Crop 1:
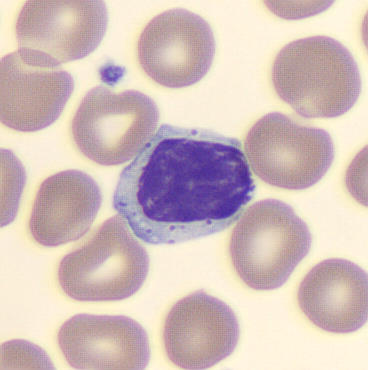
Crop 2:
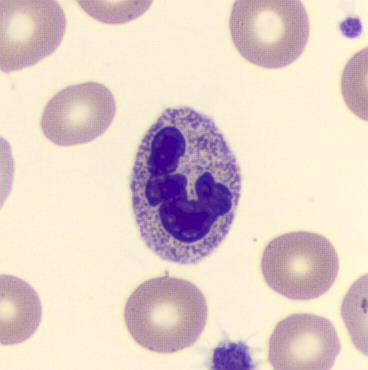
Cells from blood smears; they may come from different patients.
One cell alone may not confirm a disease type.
Crop 1: large granular lymphocyte
Crop 2: neutrophil